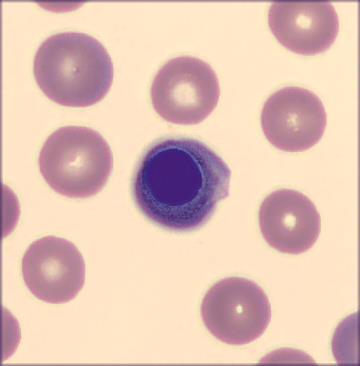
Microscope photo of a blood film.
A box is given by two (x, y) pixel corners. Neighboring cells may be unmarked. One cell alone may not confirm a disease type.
Erythroblast: (130, 134)-(230, 232)